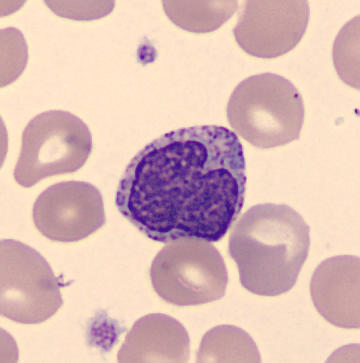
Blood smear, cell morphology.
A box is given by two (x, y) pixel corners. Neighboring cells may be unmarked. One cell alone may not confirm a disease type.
(115, 121)-(249, 245): neutrophil